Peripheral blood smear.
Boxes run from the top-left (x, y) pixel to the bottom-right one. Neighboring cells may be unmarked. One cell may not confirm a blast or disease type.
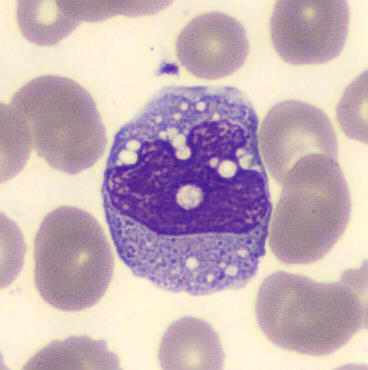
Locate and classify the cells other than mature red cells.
Monocyte: (100, 81) to (272, 298)